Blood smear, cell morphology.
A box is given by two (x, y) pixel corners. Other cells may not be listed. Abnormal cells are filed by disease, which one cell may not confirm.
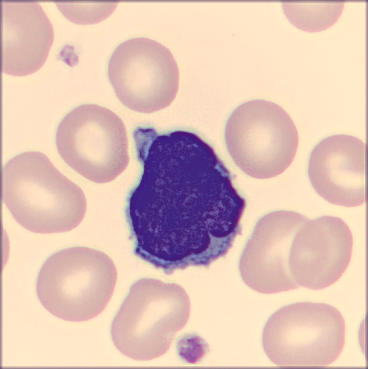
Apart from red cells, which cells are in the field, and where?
Sézary cell: (123, 125)-(246, 272)